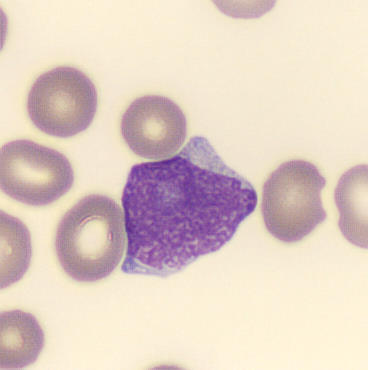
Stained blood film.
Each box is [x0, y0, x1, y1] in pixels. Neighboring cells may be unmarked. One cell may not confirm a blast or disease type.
Undifferentiated blast: [116, 136, 259, 281]